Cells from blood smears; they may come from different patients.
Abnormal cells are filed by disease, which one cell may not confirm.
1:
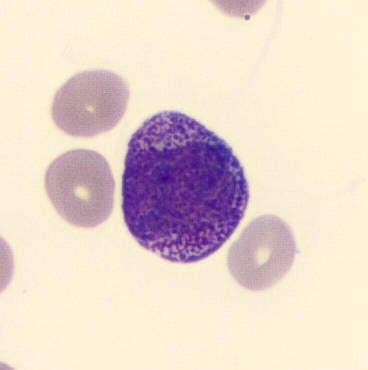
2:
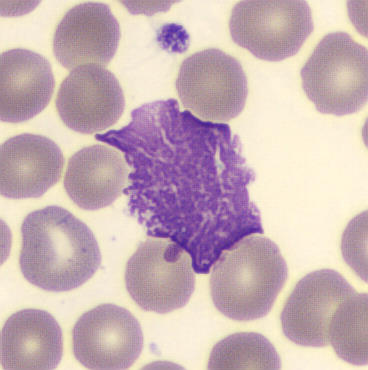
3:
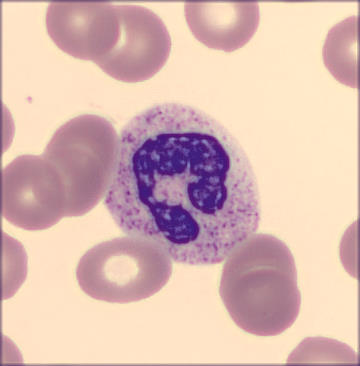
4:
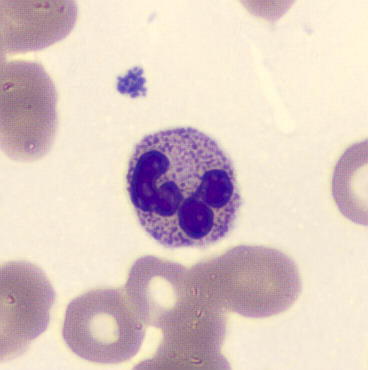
1: acute promyelocytic leukemia (AML-M3) cell
2: lysed cell
3: neutrophil
4: neutrophil